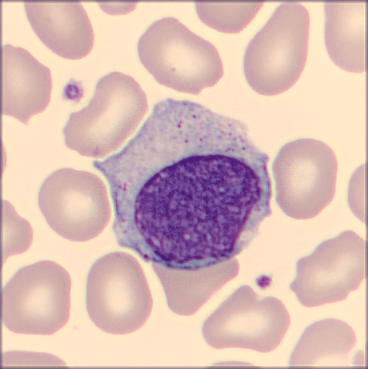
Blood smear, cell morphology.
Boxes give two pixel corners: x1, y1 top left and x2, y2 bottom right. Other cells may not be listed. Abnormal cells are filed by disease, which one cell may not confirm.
Large granular lymphocyte: x1=101 y1=97 x2=271 y2=314